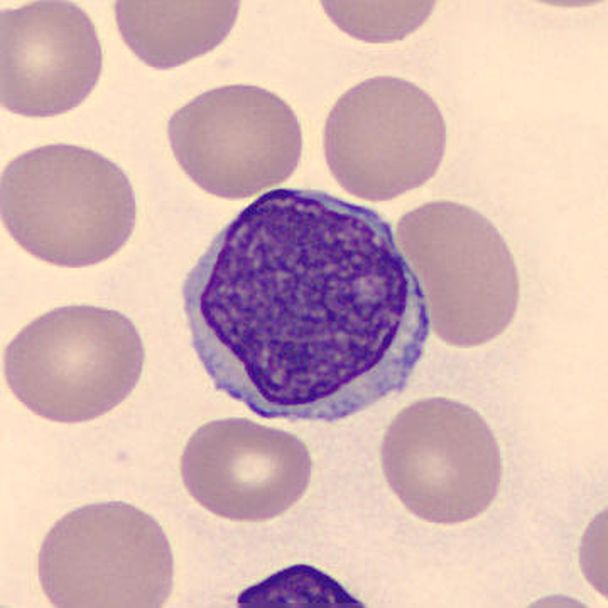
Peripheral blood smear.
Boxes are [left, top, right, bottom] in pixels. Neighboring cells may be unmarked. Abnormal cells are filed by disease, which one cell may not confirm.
Marginal zone lymphoma cell: [180, 186, 430, 426]